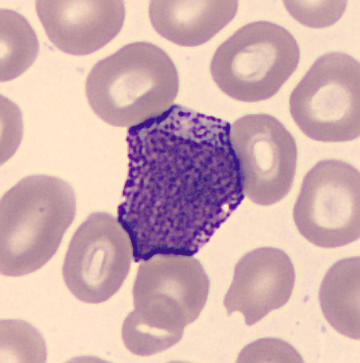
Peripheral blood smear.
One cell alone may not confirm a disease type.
Myelocyte.